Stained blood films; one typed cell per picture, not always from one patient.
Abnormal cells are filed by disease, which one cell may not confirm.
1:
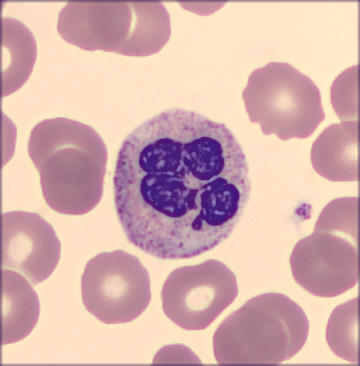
Neutrophil.
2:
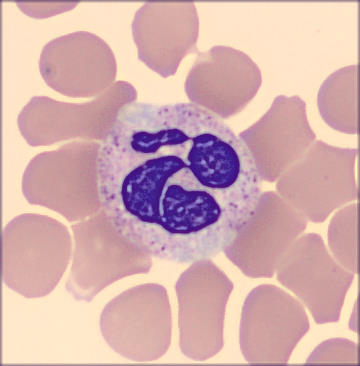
Neutrophil.
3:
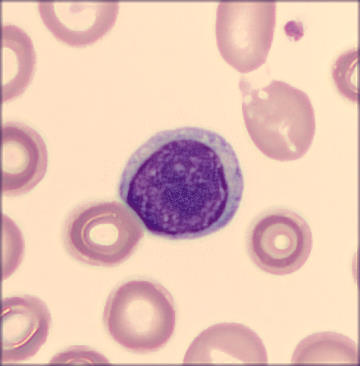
Chronic lymphocytic leukemia cell.
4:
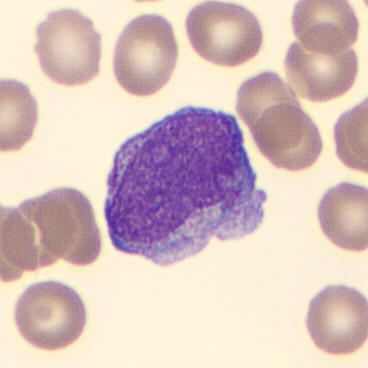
Acute promyelocytic leukemia (AML-M3) cell.
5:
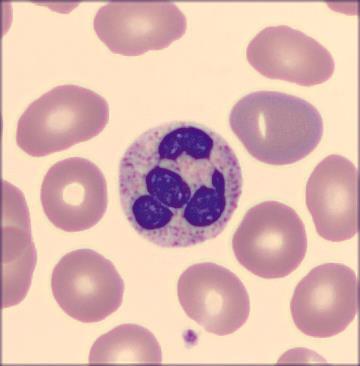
Neutrophil.
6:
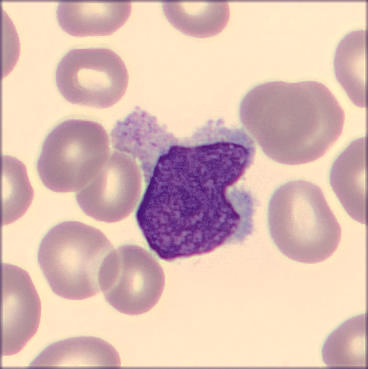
Large granular lymphocyte.